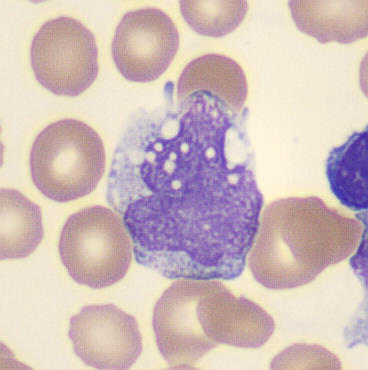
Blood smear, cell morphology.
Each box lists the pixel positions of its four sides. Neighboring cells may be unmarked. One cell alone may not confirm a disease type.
Monocyte: left=106, top=90, right=265, bottom=285